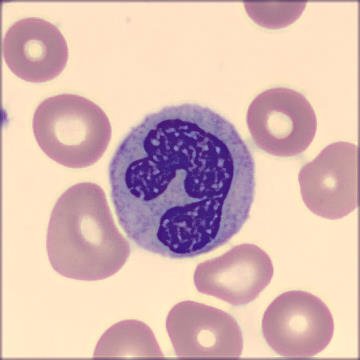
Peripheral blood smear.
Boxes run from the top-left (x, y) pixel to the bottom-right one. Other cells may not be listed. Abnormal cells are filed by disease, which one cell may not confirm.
(108, 102) to (257, 261): monocyte